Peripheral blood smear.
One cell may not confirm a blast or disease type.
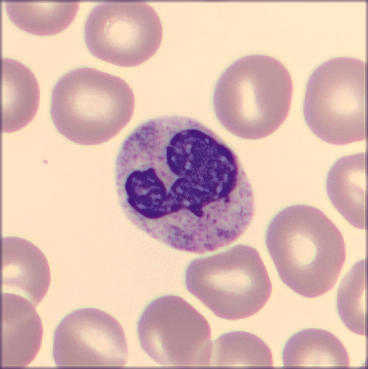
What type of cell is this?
Neutrophil.